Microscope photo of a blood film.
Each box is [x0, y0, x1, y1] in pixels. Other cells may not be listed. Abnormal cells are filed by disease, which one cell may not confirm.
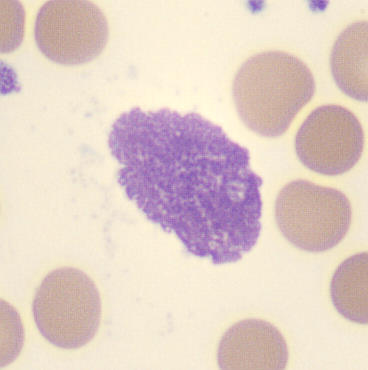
[107, 105, 267, 268]: lysed cell